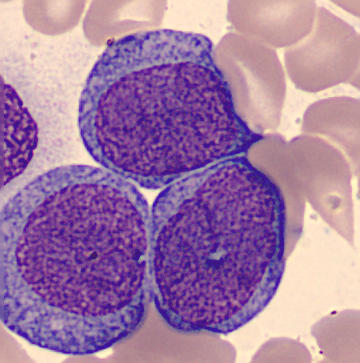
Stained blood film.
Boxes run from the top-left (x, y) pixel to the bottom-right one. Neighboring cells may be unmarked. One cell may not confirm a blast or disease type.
3 cells are marked: monoblast (3).
Monoblast: (0, 157) to (157, 356)
Monoblast: (76, 28) to (248, 189)
Monoblast: (143, 153) to (292, 340)